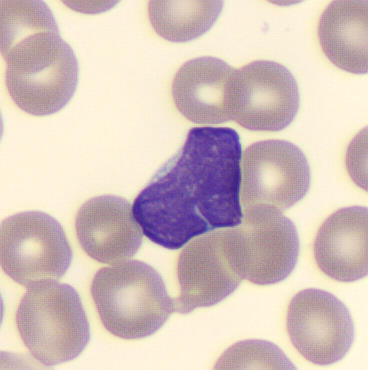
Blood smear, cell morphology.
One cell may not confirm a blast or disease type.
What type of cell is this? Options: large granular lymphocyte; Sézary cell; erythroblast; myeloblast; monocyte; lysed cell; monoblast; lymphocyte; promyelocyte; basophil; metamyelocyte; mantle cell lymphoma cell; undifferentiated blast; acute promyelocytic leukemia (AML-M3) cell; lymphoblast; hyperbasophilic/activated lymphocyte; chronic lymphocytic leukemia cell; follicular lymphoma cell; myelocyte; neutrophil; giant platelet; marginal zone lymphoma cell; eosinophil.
Follicular lymphoma cell.